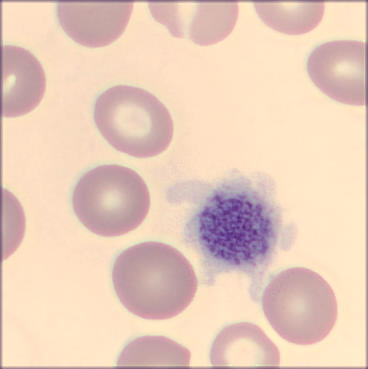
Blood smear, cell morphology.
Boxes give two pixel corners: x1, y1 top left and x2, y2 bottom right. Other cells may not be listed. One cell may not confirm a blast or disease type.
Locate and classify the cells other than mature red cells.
Giant platelet: x1=185 y1=174 x2=281 y2=290